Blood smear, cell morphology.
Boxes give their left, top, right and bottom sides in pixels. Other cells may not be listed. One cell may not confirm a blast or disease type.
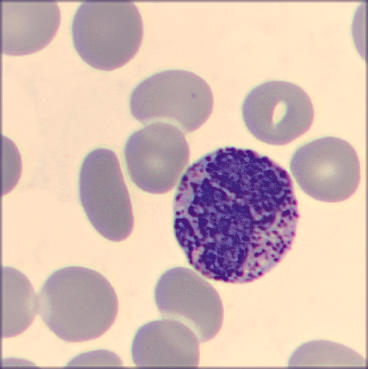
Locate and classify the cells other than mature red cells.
Basophil: left=170, top=143, right=300, bottom=285